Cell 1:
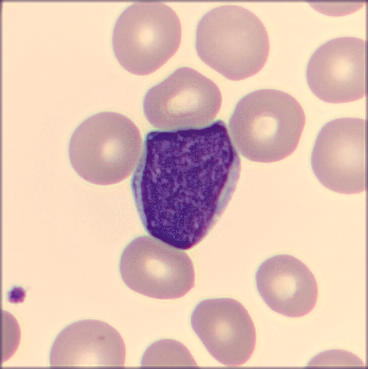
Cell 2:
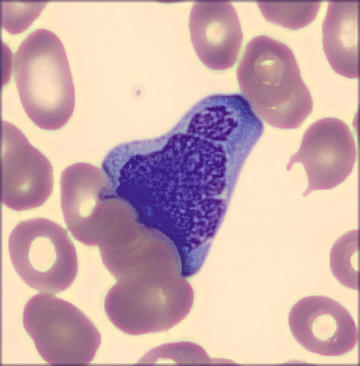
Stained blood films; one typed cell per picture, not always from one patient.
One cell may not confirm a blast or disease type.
Cell 1: chronic lymphocytic leukemia cell
Cell 2: undifferentiated blast